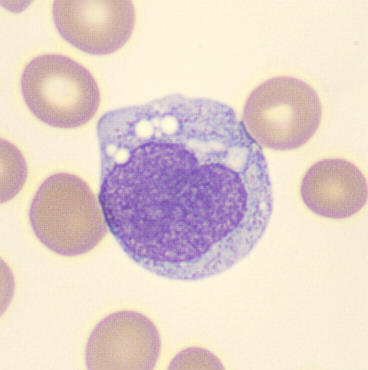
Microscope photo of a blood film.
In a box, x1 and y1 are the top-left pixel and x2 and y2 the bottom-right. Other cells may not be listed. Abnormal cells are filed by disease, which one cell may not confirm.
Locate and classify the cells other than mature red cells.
Monocyte: x1=92 y1=87 x2=272 y2=289